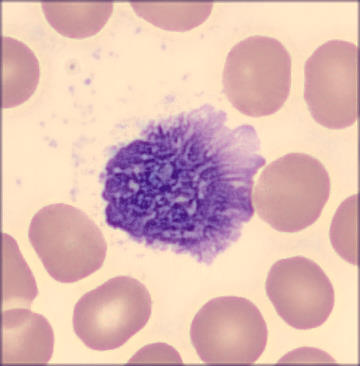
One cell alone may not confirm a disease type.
Blood smear, cell morphology.
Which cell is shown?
The cell is a lysed cell.